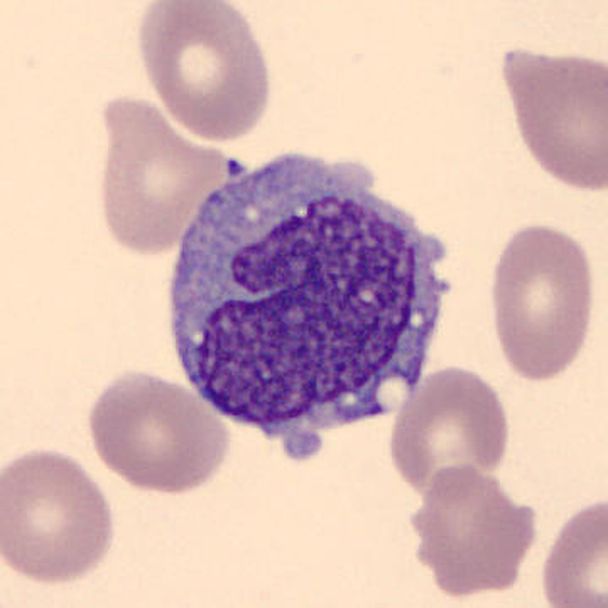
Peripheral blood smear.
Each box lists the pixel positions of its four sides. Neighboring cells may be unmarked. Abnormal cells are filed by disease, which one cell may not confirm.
left=165, top=150, right=448, bottom=440: monoblast